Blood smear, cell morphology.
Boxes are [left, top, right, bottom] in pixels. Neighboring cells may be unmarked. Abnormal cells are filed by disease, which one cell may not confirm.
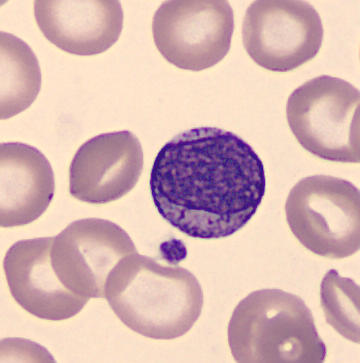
Myelocyte: [149, 123, 265, 241]